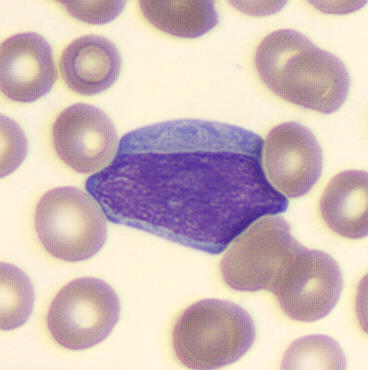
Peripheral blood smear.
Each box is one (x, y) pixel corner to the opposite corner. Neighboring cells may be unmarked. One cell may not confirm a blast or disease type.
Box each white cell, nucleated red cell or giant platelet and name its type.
Myeloblast: (83, 114) to (288, 258)